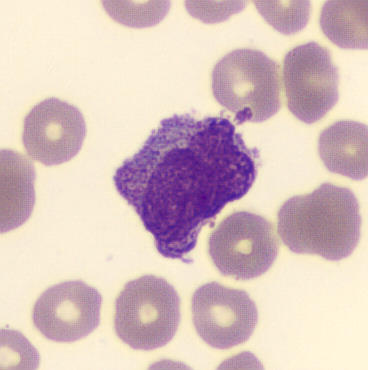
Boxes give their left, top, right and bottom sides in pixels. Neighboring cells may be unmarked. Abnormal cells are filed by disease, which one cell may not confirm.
Stained blood film.
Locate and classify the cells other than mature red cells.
Acute promyelocytic leukemia (AML-M3) cell: left=113, top=108, right=259, bottom=258